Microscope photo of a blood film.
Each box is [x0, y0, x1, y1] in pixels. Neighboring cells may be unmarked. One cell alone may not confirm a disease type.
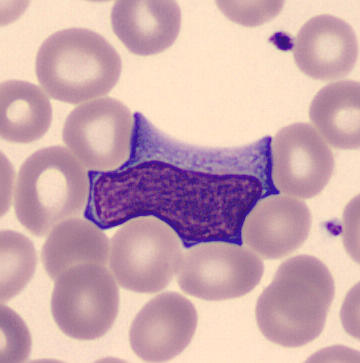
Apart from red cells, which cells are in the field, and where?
Hyperbasophilic/activated lymphocyte: [85, 117, 274, 251]